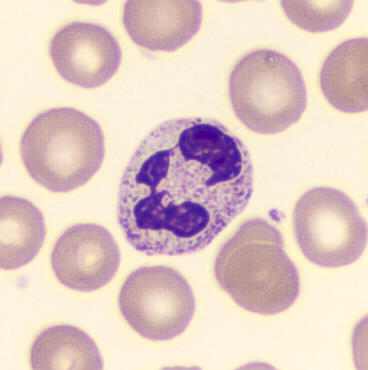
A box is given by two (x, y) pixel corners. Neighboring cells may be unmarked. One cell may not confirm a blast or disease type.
Stained blood film.
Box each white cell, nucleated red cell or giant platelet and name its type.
Neutrophil: (114, 114)-(257, 260)